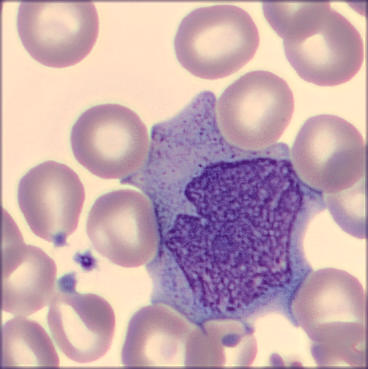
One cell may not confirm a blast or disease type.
Microscope photo of a blood film.
Classified as a monocyte.